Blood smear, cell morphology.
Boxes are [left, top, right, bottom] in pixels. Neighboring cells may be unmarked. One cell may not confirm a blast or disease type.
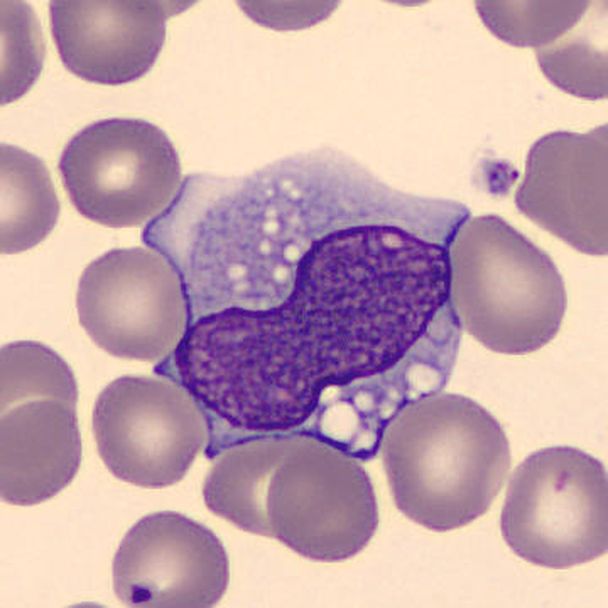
Monocyte: [159, 149, 463, 468]